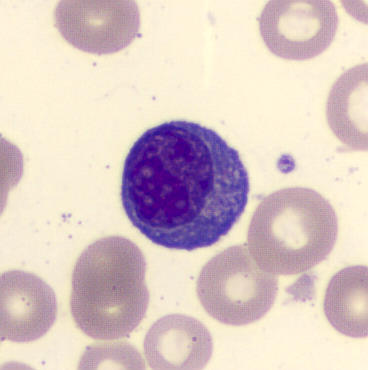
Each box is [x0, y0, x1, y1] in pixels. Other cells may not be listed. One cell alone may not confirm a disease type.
Peripheral blood smear.
Hyperbasophilic/activated lymphocyte: [118, 116, 253, 251]